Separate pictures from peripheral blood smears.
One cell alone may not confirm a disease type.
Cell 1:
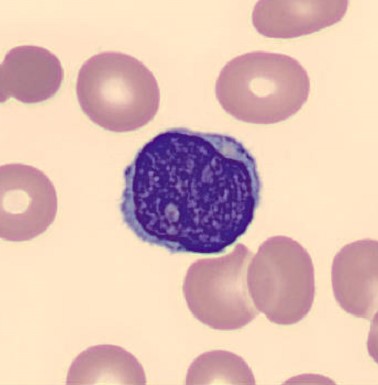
Mantle cell lymphoma cell.
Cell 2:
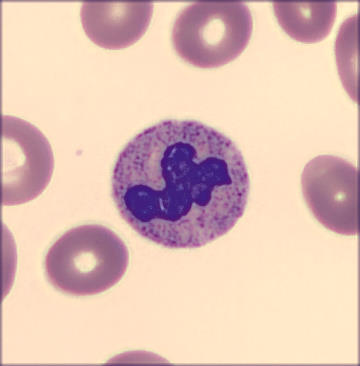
Neutrophil.
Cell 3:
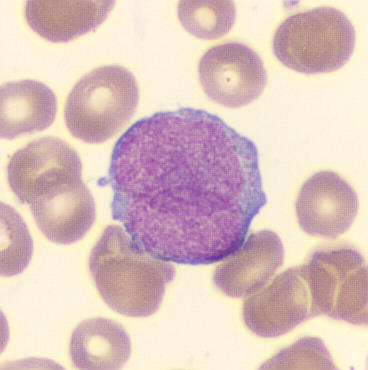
Acute promyelocytic leukemia (AML-M3) cell.
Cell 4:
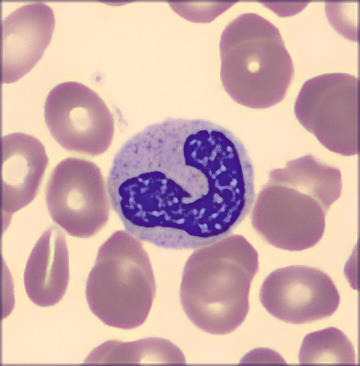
Neutrophil.
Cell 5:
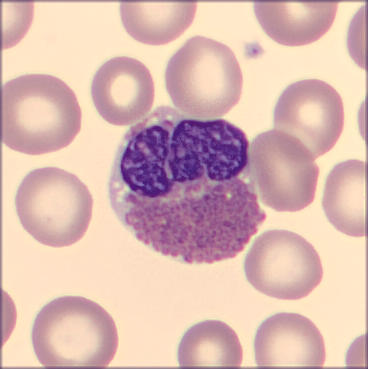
Eosinophil.
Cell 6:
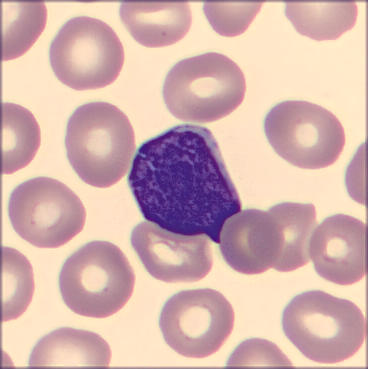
Follicular lymphoma cell.